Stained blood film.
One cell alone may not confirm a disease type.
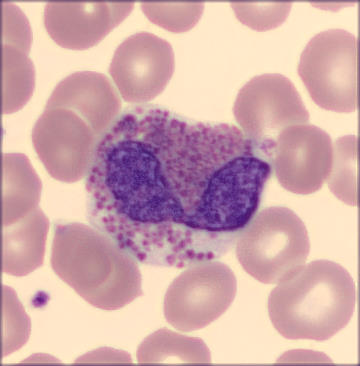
Eosinophil.